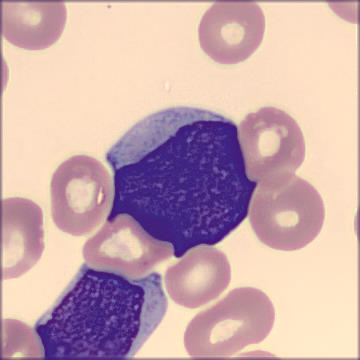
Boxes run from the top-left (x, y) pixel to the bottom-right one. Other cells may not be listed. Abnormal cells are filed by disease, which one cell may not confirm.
Microscope photo of a blood film.
Undifferentiated blast: (17, 261) to (164, 349)
Undifferentiated blast: (105, 105) to (256, 256)